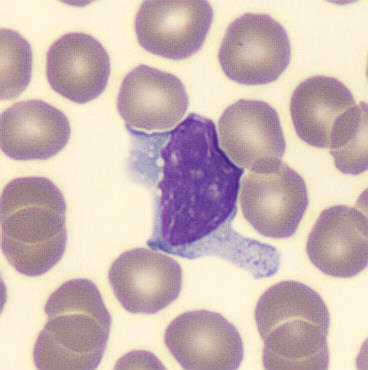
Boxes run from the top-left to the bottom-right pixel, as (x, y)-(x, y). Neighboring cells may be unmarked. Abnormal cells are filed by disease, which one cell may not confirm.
Stained blood film.
Large granular lymphocyte: (127, 110)-(245, 263)